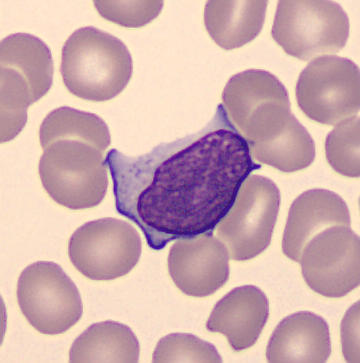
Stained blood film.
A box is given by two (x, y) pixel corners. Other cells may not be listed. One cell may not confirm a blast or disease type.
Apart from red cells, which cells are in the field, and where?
Hyperbasophilic/activated lymphocyte: (112, 107)-(254, 250)